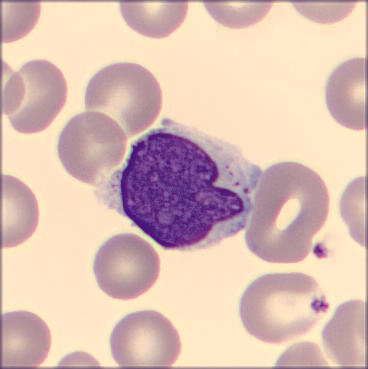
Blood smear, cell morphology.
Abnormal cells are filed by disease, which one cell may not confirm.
The cell is a large granular lymphocyte.